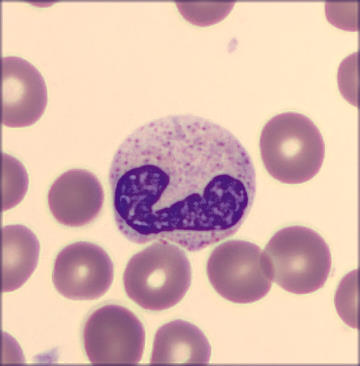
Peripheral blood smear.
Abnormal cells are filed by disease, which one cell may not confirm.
The cell is a neutrophil.